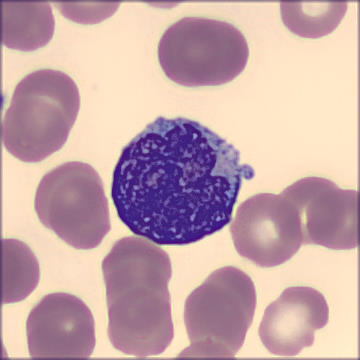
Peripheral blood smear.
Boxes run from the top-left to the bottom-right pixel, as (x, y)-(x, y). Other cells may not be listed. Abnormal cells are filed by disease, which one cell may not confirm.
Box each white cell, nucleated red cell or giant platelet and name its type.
Undifferentiated blast: (108, 114)-(242, 247)